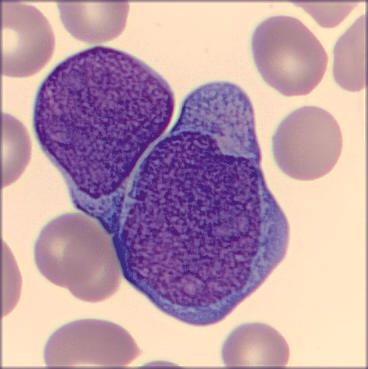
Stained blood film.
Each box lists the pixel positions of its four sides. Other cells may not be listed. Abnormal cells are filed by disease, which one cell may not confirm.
Myeloblast: left=100, top=125, right=337, bottom=369